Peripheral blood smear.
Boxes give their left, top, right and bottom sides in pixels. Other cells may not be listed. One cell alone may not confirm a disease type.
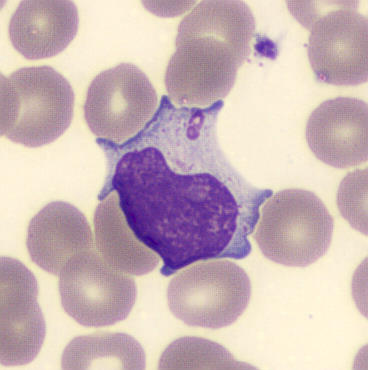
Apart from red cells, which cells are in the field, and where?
Hyperbasophilic/activated lymphocyte: left=102, top=98, right=262, bottom=277